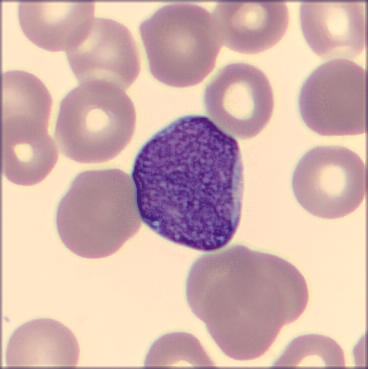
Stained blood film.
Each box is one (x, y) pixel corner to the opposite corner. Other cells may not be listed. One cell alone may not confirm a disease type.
Undifferentiated blast: (128, 114) to (246, 251)